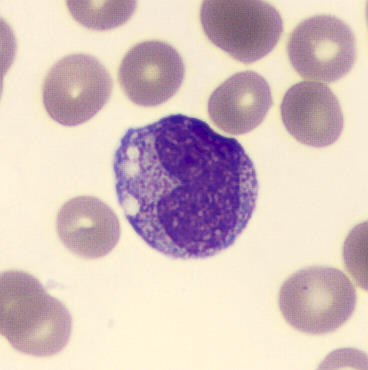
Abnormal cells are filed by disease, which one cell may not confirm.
Microscope photo of a blood film.
Cell type: metamyelocyte.